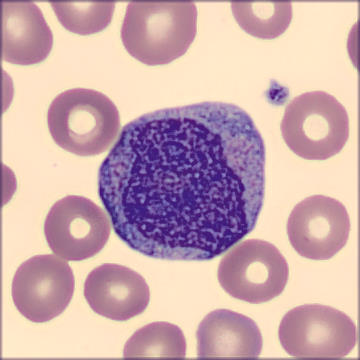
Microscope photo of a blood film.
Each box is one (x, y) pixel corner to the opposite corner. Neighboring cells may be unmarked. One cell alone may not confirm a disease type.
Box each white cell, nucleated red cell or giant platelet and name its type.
Acute promyelocytic leukemia (AML-M3) cell: (96, 100) to (269, 263)